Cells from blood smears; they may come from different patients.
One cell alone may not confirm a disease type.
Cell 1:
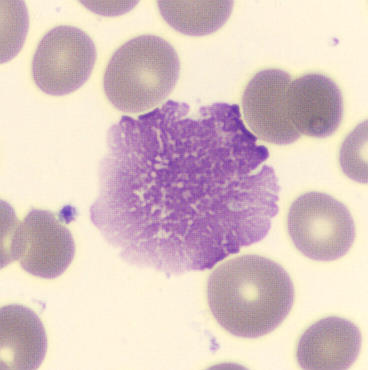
Lysed cell.
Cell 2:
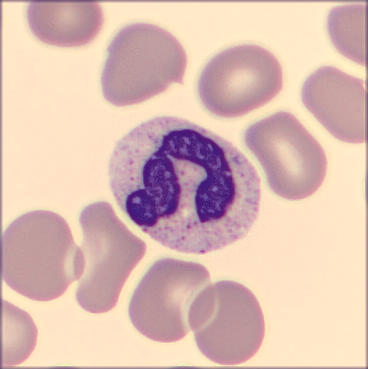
Neutrophil.
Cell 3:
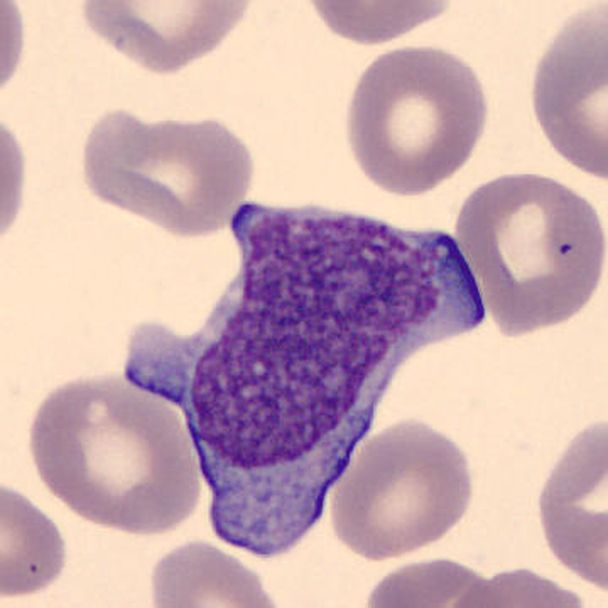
Myeloblast.
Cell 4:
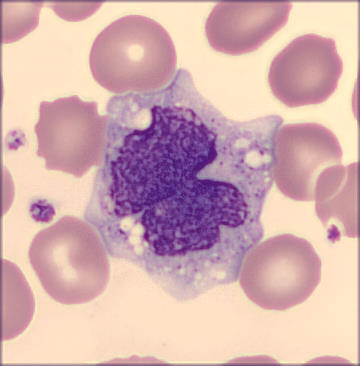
Monocyte.